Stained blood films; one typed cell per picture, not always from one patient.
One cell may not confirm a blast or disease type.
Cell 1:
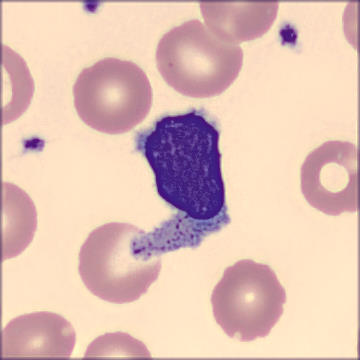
Large granular lymphocyte.
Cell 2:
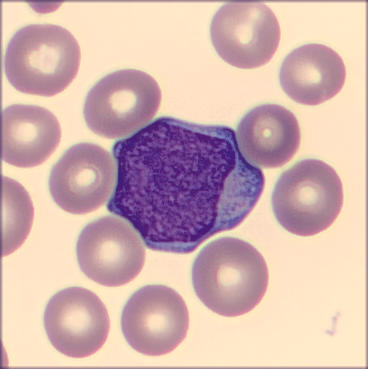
Myeloblast.
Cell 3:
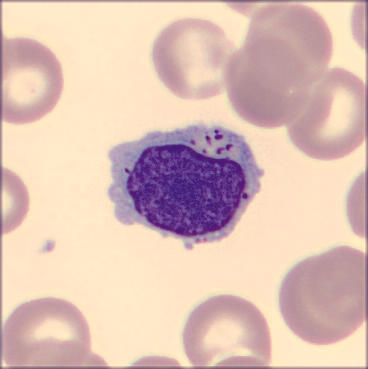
Large granular lymphocyte.